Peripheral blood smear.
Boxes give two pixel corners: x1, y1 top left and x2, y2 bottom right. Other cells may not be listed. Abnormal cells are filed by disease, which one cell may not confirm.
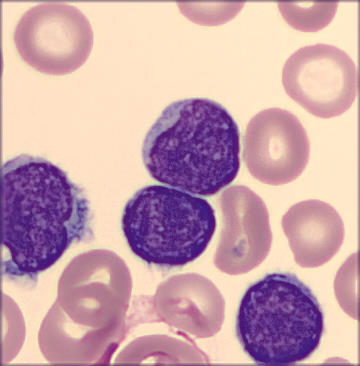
4 cells are marked: chronic lymphocytic leukemia cell (4).
Chronic lymphocytic leukemia cell: x1=0 y1=163 x2=98 y2=270
Chronic lymphocytic leukemia cell: x1=120 y1=183 x2=218 y2=269
Chronic lymphocytic leukemia cell: x1=142 y1=95 x2=239 y2=196
Chronic lymphocytic leukemia cell: x1=234 y1=271 x2=326 y2=364